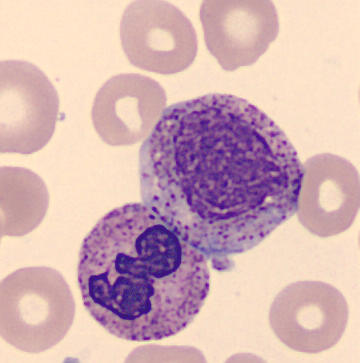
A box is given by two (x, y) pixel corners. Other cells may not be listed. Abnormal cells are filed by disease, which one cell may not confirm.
Peripheral blood smear.
Myelocyte: (138, 91)-(301, 256)